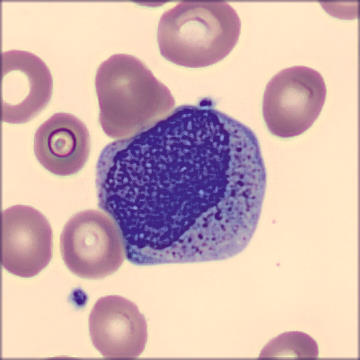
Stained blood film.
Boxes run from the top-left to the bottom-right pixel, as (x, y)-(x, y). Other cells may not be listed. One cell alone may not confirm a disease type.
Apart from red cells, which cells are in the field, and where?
Acute promyelocytic leukemia (AML-M3) cell: (93, 99)-(270, 265)